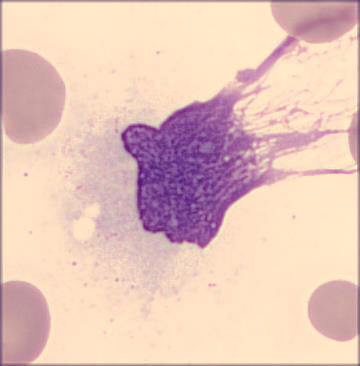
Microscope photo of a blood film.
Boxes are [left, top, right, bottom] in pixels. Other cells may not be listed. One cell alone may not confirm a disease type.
Lysed cell: [121, 97, 257, 249]